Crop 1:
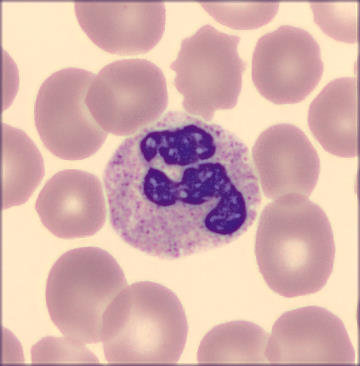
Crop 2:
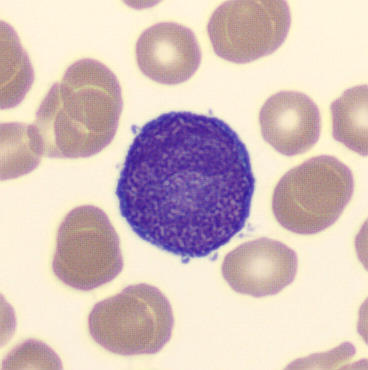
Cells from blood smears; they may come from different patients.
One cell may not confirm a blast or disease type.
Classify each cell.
Crop 1: neutrophil
Crop 2: myeloblast